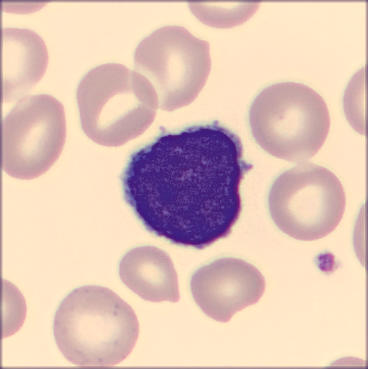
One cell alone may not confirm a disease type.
Peripheral blood smear.
The cell is a Sézary cell.